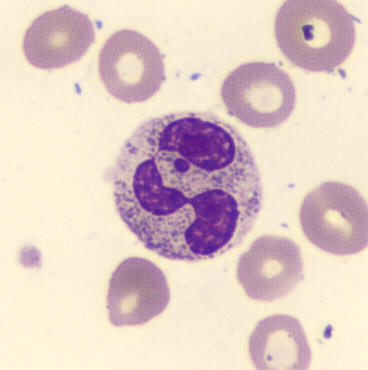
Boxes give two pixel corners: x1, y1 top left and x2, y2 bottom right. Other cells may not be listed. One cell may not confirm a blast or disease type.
Stained blood film.
Neutrophil: x1=107 y1=109 x2=265 y2=264